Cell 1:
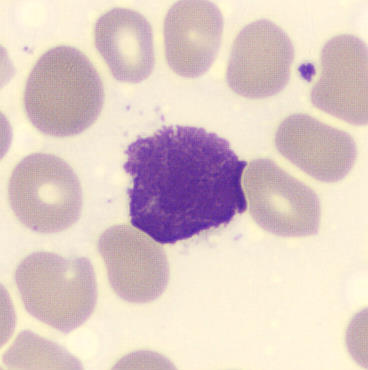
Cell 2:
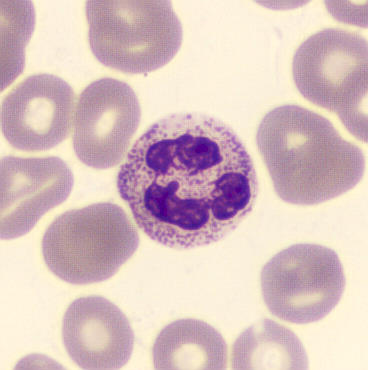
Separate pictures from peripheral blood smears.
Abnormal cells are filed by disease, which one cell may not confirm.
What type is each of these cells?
Cell 1: chronic lymphocytic leukemia cell
Cell 2: neutrophil